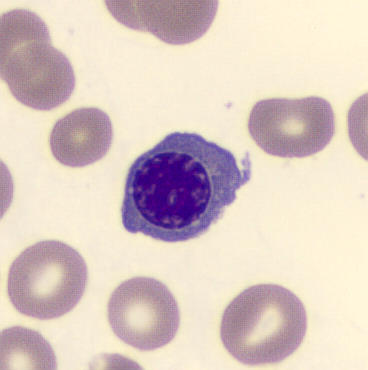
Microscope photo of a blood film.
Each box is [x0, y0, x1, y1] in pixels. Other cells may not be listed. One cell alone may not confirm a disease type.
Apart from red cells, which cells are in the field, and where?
Erythroblast: [118, 128, 242, 244]